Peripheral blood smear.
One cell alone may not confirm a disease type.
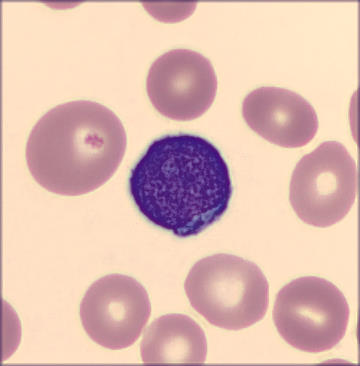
Lymphoblast.